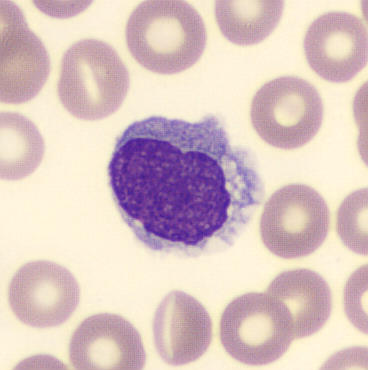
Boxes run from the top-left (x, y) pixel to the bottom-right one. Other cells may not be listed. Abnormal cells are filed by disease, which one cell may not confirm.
Microscope photo of a blood film.
(105, 113) to (262, 261): monocyte